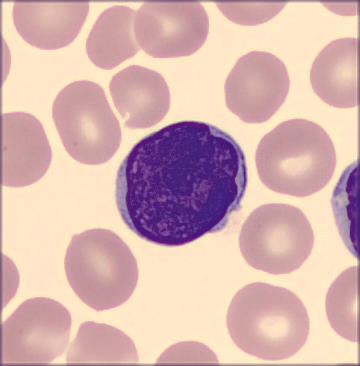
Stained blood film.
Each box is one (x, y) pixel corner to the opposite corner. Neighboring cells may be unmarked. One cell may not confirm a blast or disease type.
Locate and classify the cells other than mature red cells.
Sézary cell: (114, 119) to (249, 246)